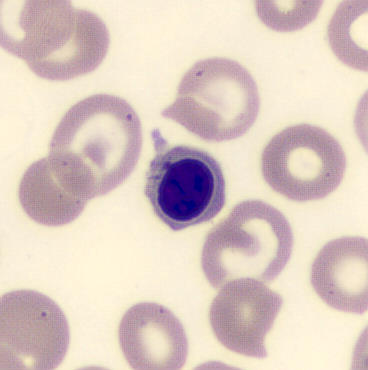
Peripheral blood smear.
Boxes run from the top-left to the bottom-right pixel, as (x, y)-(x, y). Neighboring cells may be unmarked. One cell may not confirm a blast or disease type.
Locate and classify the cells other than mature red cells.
Erythroblast: (143, 142)-(230, 229)